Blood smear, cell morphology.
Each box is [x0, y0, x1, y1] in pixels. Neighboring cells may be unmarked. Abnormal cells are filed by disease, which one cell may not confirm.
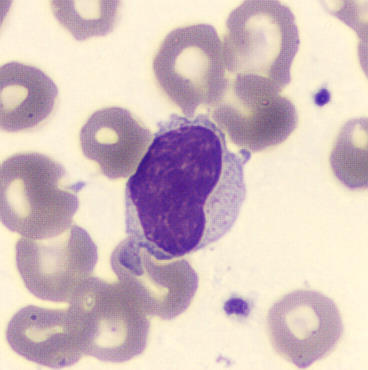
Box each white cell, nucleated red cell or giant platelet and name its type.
Lymphocyte: [124, 112, 248, 259]